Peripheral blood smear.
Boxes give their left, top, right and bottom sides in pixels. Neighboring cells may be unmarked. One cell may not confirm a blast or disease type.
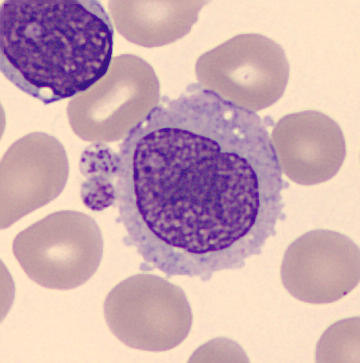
Monoblast: left=115, top=84, right=284, bottom=278